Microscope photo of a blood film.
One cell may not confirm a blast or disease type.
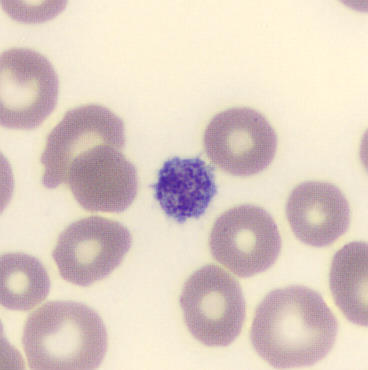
Giant platelet.